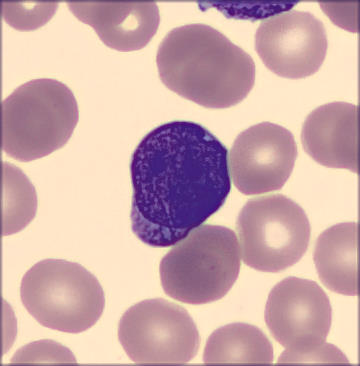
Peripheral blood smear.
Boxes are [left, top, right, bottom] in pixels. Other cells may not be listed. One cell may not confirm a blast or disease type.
Acute promyelocytic leukemia (AML-M3) cell: [128, 118, 230, 248]